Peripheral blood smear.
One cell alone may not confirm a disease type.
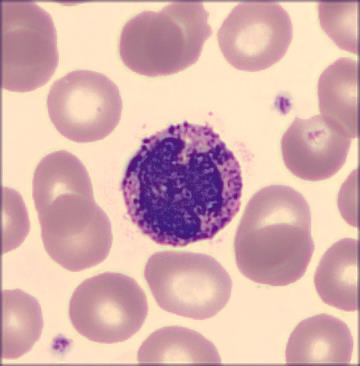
Cell type: basophil.